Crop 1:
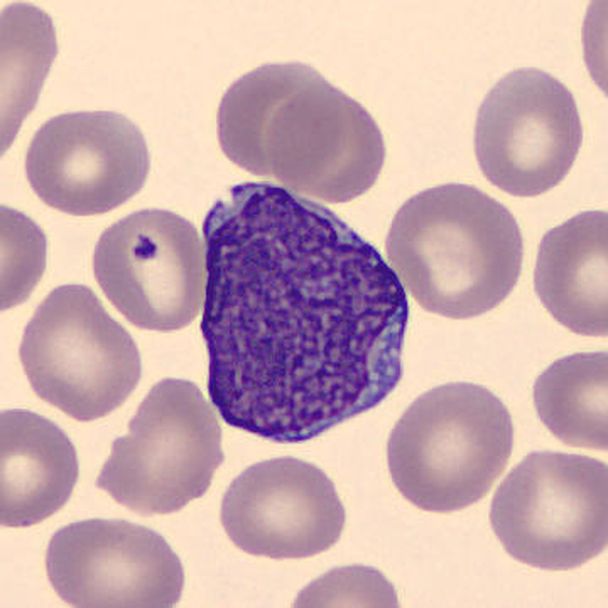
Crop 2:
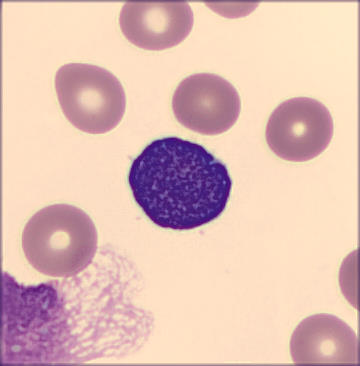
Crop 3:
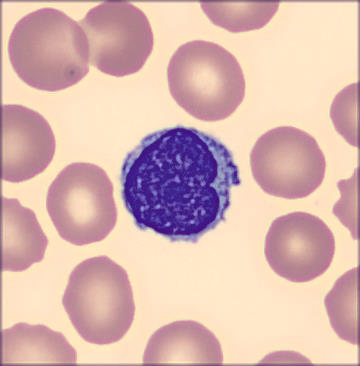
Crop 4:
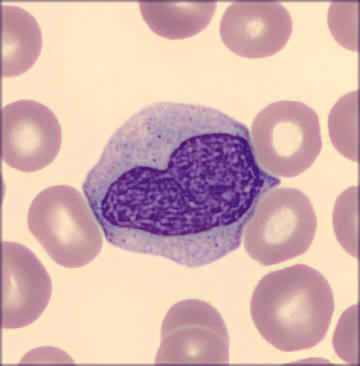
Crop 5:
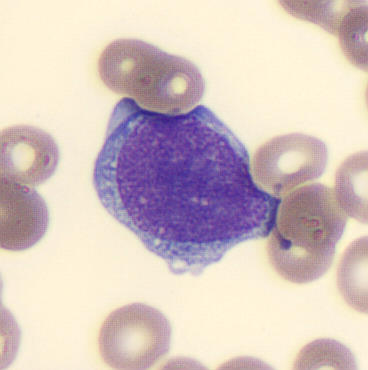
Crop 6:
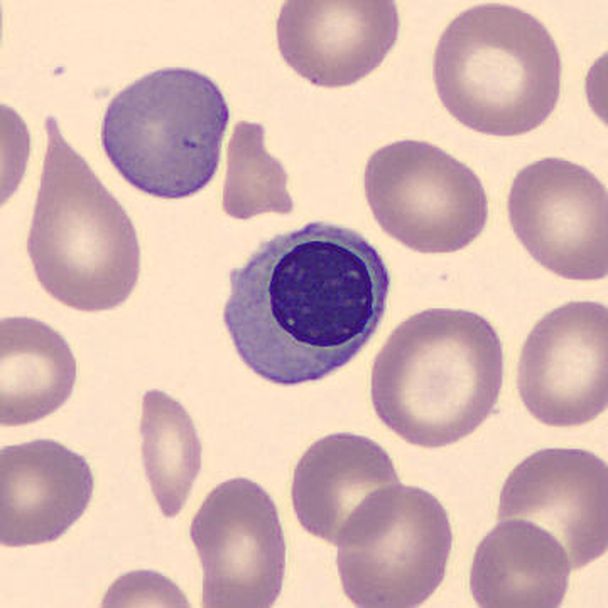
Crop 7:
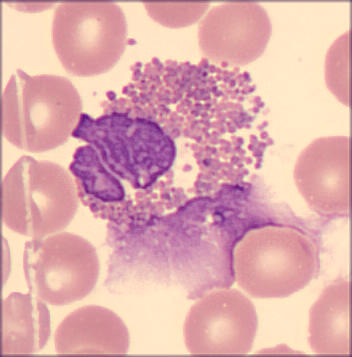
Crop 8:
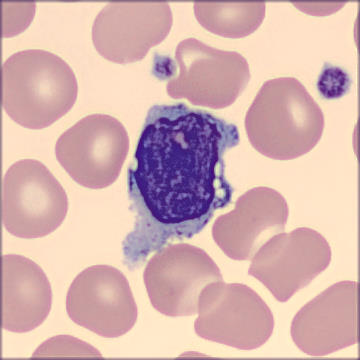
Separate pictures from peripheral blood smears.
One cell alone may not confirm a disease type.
Crop 1: myeloblast
Crop 2: lymphoblast
Crop 3: follicular lymphoma cell
Crop 4: monocyte
Crop 5: undifferentiated blast
Crop 6: erythroblast
Crop 7: eosinophil
Crop 8: large granular lymphocyte